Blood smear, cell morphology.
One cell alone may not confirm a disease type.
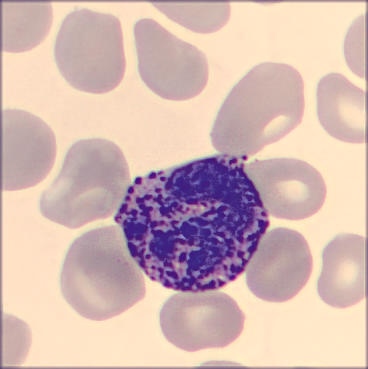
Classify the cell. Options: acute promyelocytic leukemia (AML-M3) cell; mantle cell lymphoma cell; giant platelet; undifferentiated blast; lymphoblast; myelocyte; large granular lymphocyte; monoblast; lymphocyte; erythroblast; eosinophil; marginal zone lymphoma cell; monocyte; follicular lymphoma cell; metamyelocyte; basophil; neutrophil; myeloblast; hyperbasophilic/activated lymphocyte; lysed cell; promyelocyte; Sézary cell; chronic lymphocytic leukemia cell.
The cell is a basophil.